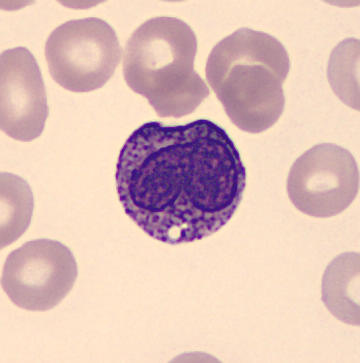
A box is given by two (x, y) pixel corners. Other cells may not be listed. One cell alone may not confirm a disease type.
Microscope photo of a blood film.
Metamyelocyte: (113, 118)-(249, 246)